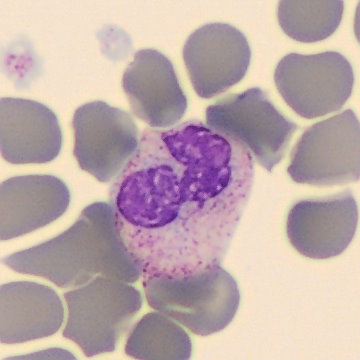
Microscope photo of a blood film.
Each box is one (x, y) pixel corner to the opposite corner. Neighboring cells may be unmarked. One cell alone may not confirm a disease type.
Neutrophil: (109, 117) to (255, 306)